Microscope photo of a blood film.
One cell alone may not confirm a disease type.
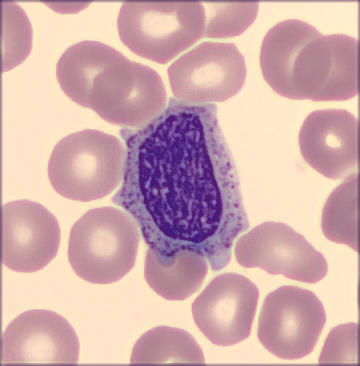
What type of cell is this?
The cell is a myelocyte.